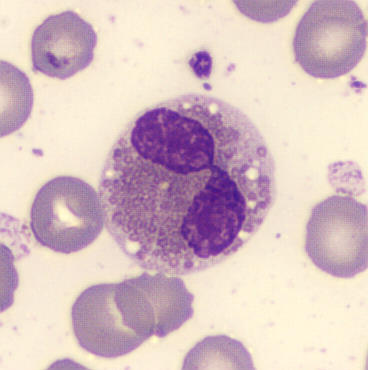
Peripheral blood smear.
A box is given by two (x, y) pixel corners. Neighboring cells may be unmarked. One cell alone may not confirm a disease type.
Eosinophil: (95, 90)-(277, 279)